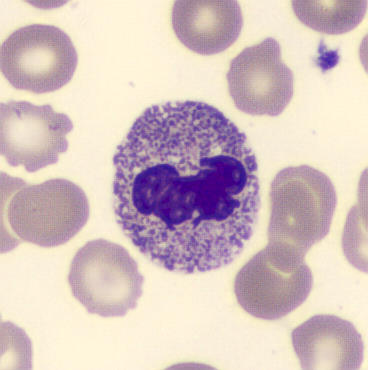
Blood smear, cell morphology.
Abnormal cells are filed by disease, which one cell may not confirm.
Neutrophil.